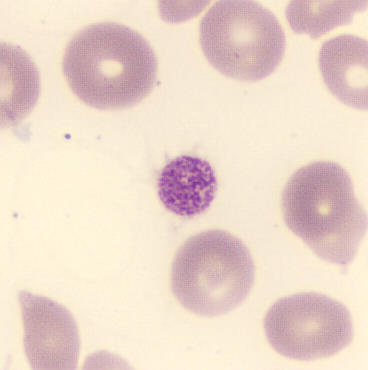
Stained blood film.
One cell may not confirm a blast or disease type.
Cell type: giant platelet.